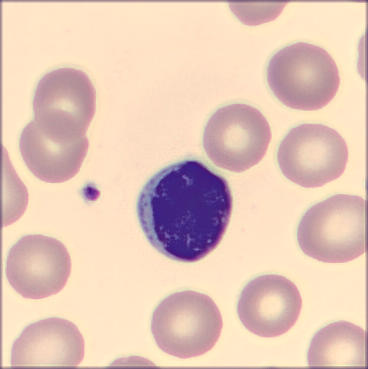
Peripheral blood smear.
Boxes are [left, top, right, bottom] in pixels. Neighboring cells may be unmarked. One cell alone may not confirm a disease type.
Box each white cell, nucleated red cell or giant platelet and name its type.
Chronic lymphocytic leukemia cell: [135, 156, 233, 261]